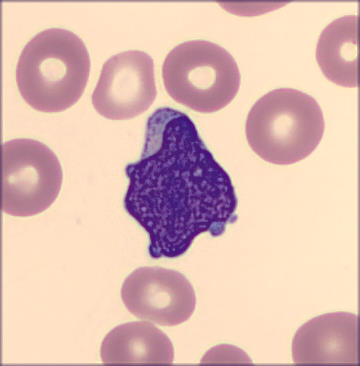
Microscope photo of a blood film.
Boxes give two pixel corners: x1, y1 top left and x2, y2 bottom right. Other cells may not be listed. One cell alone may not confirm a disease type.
x1=122 y1=104 x2=239 y2=259: lymphoblast